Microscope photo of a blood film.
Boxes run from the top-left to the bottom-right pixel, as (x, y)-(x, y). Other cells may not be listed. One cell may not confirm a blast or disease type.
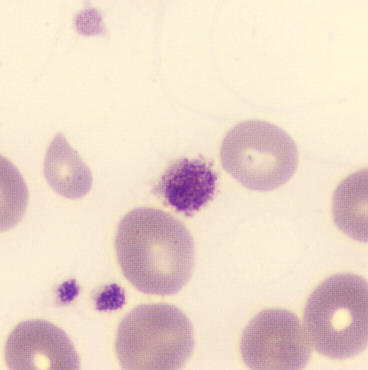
(141, 142)-(228, 221): giant platelet